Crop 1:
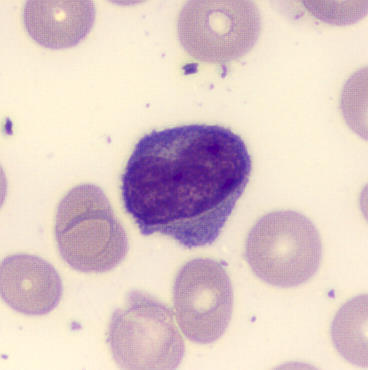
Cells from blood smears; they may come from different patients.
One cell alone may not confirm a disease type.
Lymphoblast.
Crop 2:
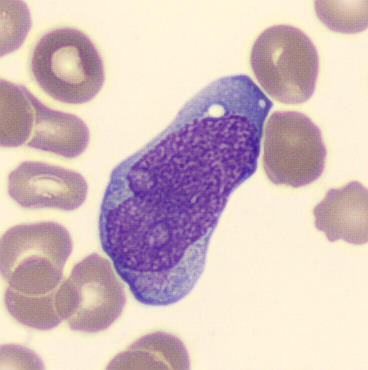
Myeloblast.